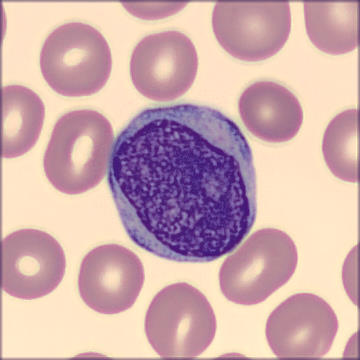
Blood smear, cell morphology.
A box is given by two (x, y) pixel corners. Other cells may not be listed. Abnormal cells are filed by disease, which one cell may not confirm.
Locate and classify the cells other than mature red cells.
Chronic lymphocytic leukemia cell: (106, 102)-(259, 264)